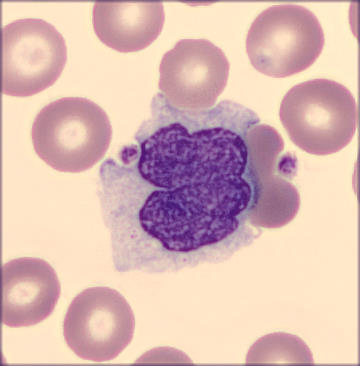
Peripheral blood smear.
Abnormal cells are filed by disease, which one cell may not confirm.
The cell is a monocyte.